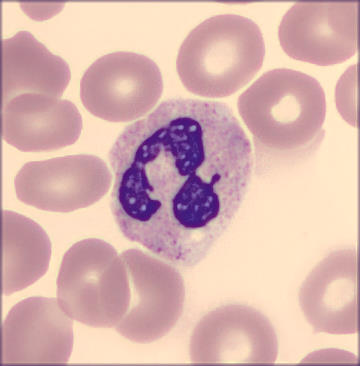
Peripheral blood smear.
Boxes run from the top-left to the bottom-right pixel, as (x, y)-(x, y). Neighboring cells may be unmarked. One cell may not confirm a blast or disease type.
Neutrophil: (110, 96)-(252, 267)